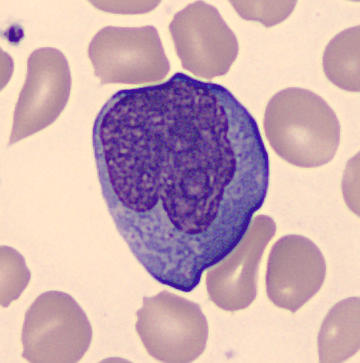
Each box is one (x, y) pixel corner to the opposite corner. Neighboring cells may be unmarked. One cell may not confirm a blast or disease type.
Peripheral blood smear.
(90, 64) to (271, 295): hyperbasophilic/activated lymphocyte